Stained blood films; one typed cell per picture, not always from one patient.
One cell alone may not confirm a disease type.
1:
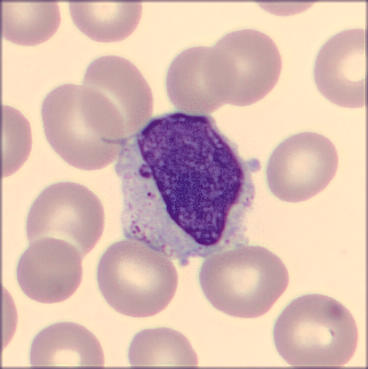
Large granular lymphocyte.
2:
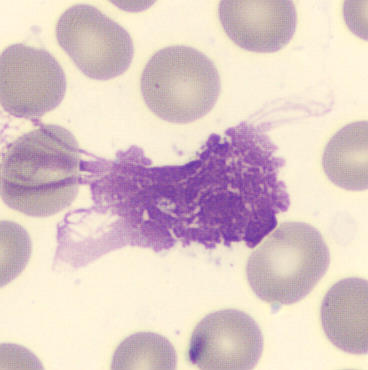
Lysed cell.